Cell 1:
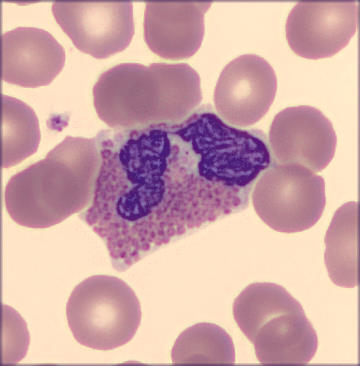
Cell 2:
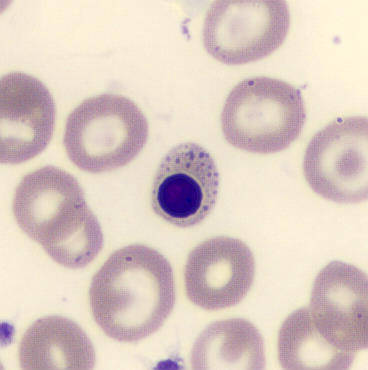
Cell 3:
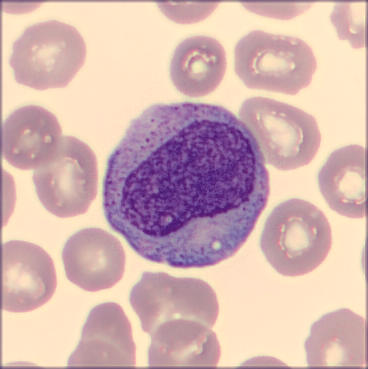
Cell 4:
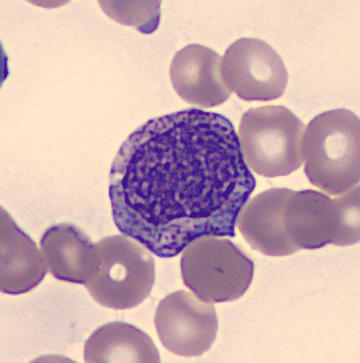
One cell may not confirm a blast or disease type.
Stained blood films; one typed cell per picture, not always from one patient.
Cell 1: eosinophil
Cell 2: erythroblast
Cell 3: monocyte
Cell 4: myelocyte